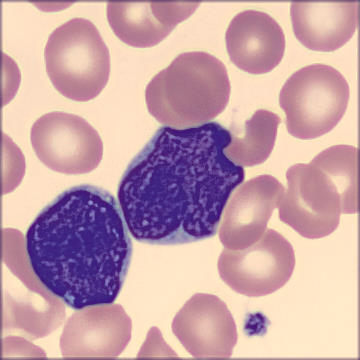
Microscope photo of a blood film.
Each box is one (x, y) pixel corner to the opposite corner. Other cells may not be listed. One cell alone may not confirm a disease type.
Undifferentiated blast: (23, 185) to (133, 307)
Undifferentiated blast: (117, 120) to (245, 246)